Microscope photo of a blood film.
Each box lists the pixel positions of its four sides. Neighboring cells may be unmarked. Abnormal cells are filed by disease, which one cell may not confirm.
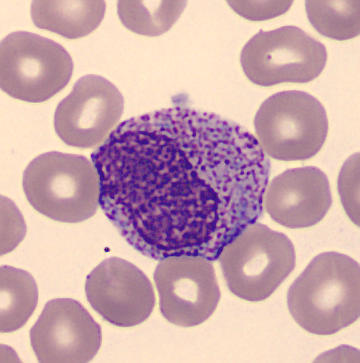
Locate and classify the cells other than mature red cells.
Promyelocyte: left=89, top=95, right=267, bottom=263